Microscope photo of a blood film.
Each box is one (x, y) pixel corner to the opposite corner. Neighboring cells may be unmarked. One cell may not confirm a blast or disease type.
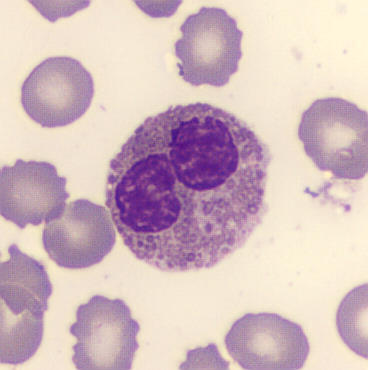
Eosinophil: (102, 99) to (273, 275)